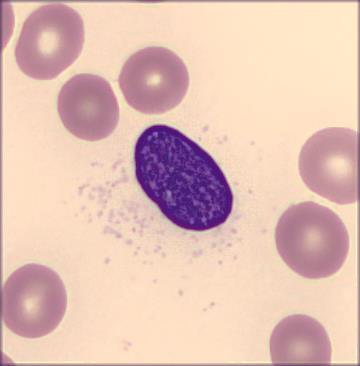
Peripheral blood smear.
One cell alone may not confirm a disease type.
Lysed cell.